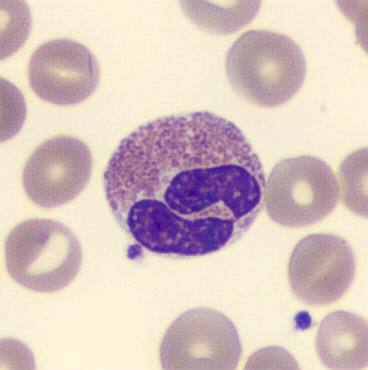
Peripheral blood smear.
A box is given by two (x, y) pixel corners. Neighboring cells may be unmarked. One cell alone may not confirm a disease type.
(102, 106)-(268, 259): eosinophil